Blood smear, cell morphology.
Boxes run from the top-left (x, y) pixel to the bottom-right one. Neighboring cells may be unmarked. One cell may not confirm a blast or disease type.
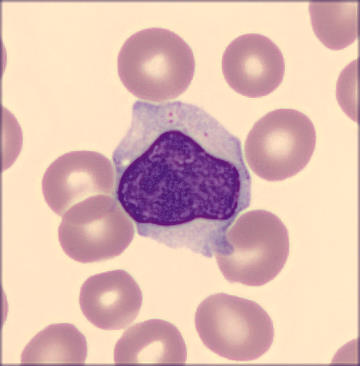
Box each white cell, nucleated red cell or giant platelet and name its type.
Large granular lymphocyte: (111, 99) to (252, 257)